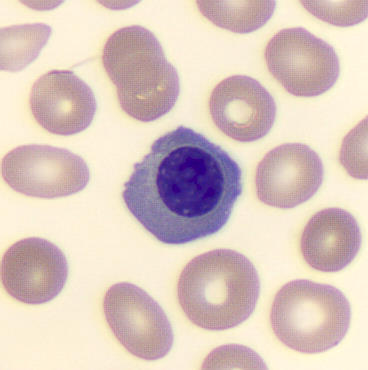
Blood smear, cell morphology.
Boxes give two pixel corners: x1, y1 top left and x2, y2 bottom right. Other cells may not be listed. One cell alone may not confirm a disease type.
Erythroblast: x1=121 y1=122 x2=245 y2=249